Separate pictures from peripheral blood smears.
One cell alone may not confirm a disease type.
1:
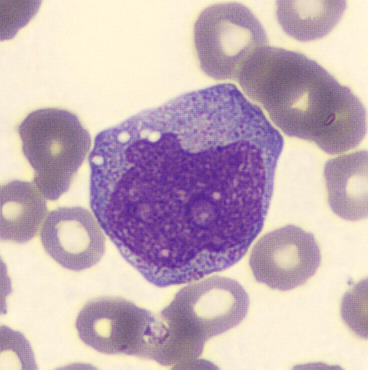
Monoblast.
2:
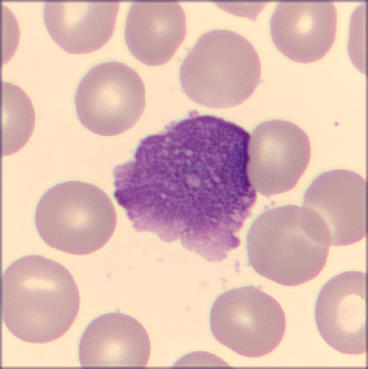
Lysed cell.
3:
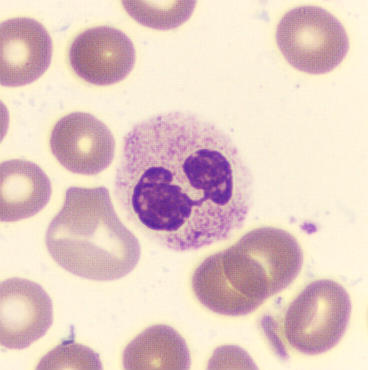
Neutrophil.